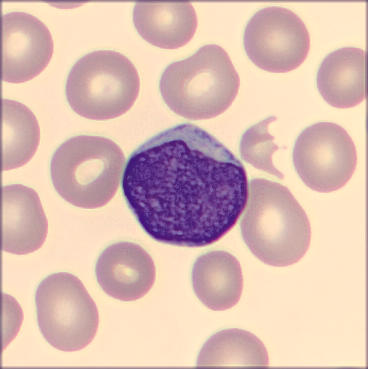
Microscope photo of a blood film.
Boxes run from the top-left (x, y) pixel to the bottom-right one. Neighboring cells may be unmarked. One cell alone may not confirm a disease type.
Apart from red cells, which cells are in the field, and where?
Chronic lymphocytic leukemia cell: (120, 122) to (249, 249)